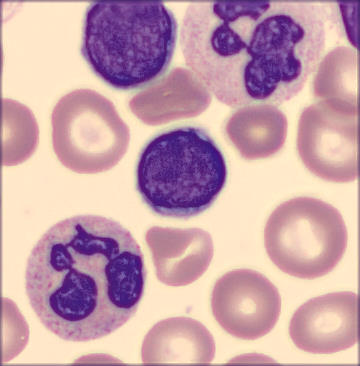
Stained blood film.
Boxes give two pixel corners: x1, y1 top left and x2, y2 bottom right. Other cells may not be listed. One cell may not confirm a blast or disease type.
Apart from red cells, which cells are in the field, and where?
5 cells are marked: chronic lymphocytic leukemia cell (3) and neutrophil (2).
Neutrophil: x1=22 y1=204 x2=138 y2=341
Chronic lymphocytic leukemia cell: x1=79 y1=0 x2=178 y2=90
Chronic lymphocytic leukemia cell: x1=132 y1=122 x2=228 y2=220
Neutrophil: x1=164 y1=2 x2=325 y2=94
Chronic lymphocytic leukemia cell: x1=334 y1=1 x2=359 y2=58